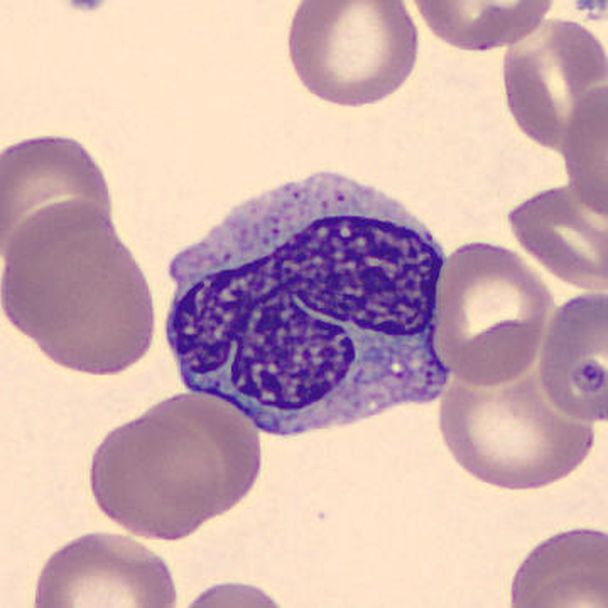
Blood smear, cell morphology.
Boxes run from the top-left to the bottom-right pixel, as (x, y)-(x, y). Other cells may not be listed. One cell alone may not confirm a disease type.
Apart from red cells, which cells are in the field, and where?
Monocyte: (163, 168)-(453, 441)